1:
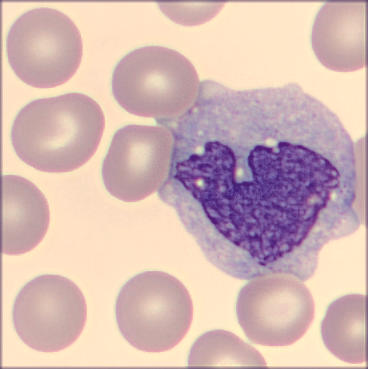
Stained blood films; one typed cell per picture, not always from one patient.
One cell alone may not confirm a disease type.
Monocyte.
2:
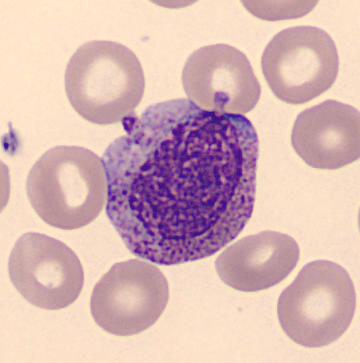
Myelocyte.
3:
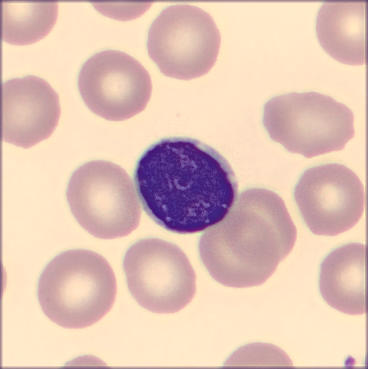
Chronic lymphocytic leukemia cell.
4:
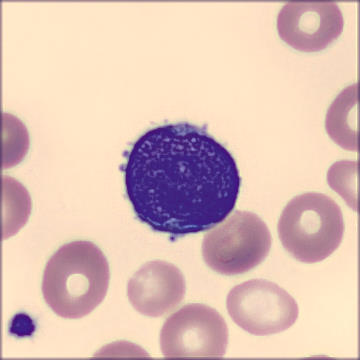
Undifferentiated blast.
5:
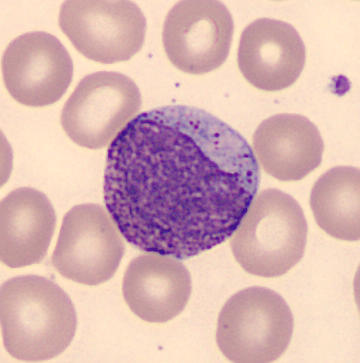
Large granular lymphocyte.
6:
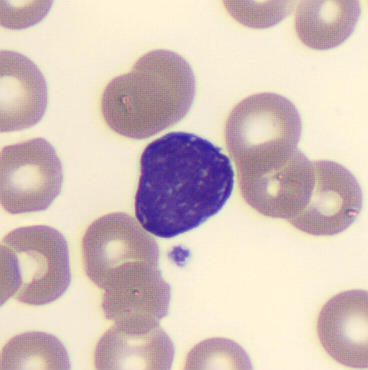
Lymphoblast.